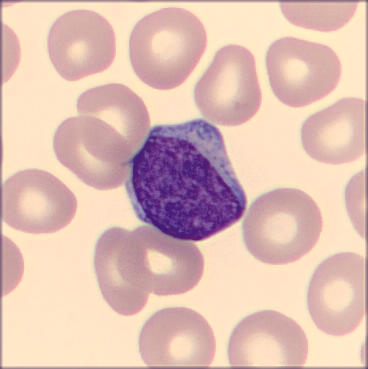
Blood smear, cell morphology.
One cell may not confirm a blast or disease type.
Lymphocyte.